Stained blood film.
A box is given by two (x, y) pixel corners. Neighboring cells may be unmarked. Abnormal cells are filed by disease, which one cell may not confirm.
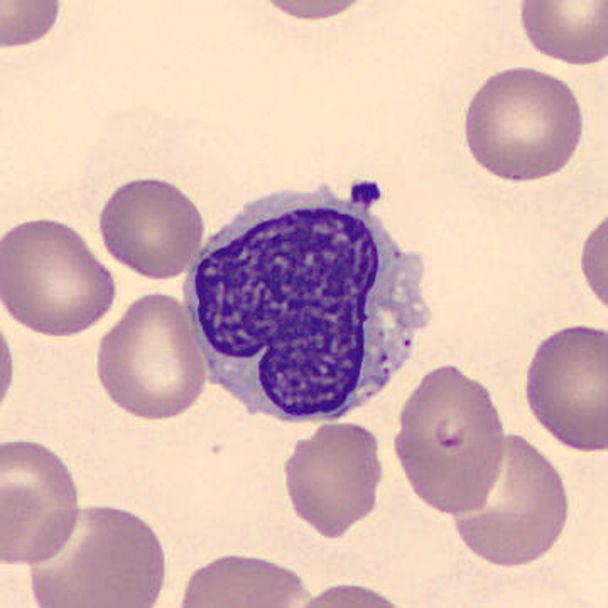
(184, 178)-(429, 425): monocyte